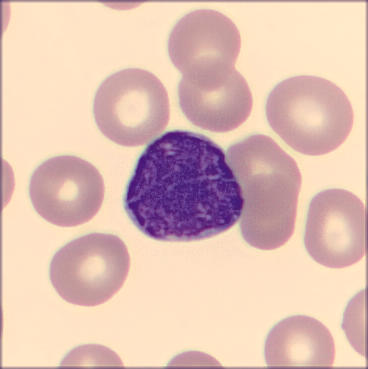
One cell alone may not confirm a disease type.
Stained blood film.
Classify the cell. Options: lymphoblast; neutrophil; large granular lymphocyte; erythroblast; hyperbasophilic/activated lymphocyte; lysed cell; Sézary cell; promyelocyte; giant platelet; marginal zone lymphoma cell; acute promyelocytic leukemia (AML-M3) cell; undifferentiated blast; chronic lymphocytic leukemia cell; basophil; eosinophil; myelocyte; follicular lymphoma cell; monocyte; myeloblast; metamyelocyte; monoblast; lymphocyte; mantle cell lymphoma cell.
Lymphoblast.